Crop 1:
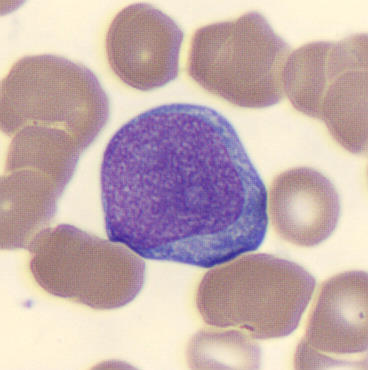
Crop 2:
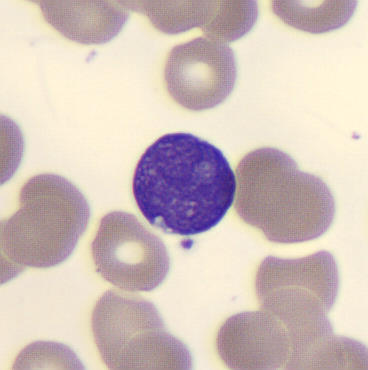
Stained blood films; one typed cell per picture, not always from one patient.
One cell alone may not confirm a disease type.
Crop 1: monoblast
Crop 2: undifferentiated blast